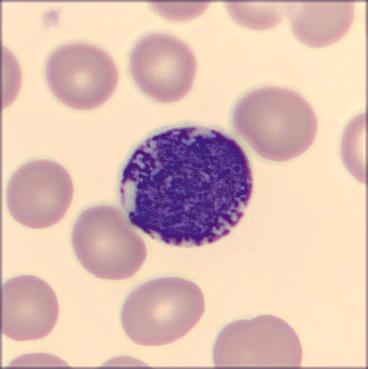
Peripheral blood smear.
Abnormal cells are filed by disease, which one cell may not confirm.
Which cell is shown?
Basophil.